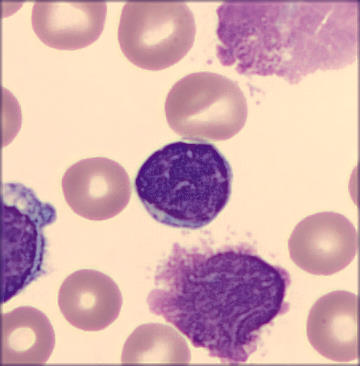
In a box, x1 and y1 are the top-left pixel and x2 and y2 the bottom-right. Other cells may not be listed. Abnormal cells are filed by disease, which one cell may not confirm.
Stained blood film.
3 cells are marked: lysed cell (2) and chronic lymphocytic leukemia cell (1).
Chronic lymphocytic leukemia cell: x1=133 y1=137 x2=233 y2=230
Lysed cell: x1=134 y1=249 x2=276 y2=366
Lysed cell: x1=200 y1=0 x2=354 y2=112